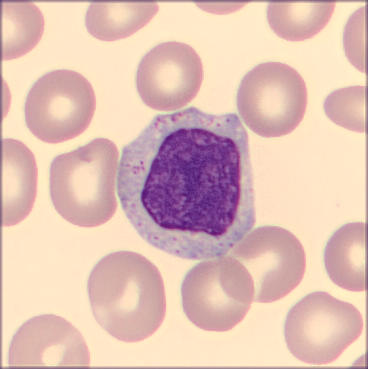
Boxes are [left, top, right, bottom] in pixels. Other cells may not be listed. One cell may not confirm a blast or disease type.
Peripheral blood smear.
[116, 104, 255, 260]: large granular lymphocyte